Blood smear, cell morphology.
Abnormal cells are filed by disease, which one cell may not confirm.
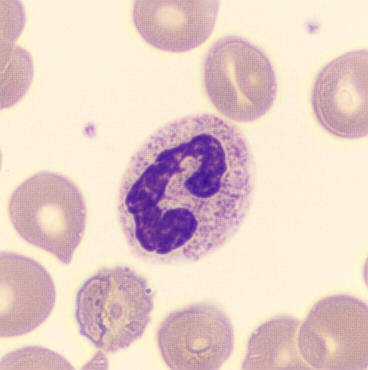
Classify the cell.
The cell is a neutrophil.